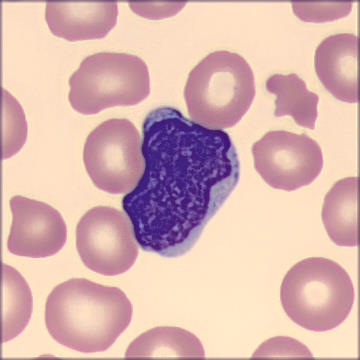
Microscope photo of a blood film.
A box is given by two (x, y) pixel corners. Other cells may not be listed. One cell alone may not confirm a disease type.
Undifferentiated blast: (121, 104)-(242, 258)